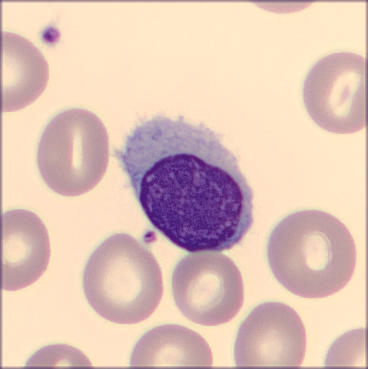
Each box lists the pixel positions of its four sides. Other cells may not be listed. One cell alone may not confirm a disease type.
Peripheral blood smear.
Marginal zone lymphoma cell: left=121, top=115, right=254, bottom=254